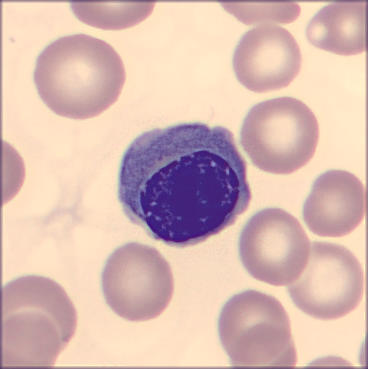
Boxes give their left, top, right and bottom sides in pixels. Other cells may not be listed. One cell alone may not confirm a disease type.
Microscope photo of a blood film.
left=117, top=119, right=250, bottom=248: erythroblast